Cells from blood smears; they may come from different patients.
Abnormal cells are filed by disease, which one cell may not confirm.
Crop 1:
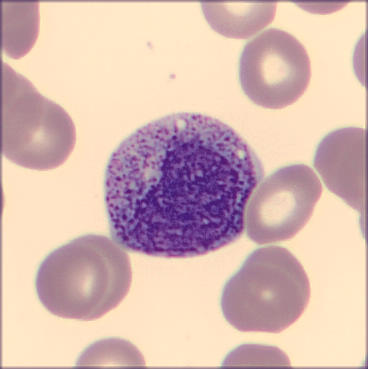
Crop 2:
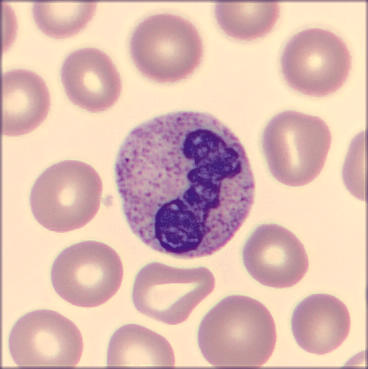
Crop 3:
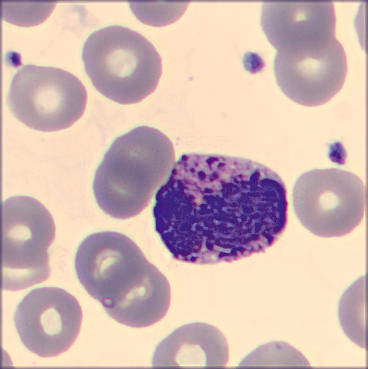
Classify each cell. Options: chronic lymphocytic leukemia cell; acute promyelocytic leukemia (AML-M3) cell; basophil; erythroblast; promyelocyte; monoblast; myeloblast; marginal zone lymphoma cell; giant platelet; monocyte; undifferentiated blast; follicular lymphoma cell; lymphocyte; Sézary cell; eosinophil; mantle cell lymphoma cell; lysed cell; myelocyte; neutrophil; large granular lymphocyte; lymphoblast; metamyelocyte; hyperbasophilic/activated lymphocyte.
Crop 1: myelocyte
Crop 2: neutrophil
Crop 3: basophil